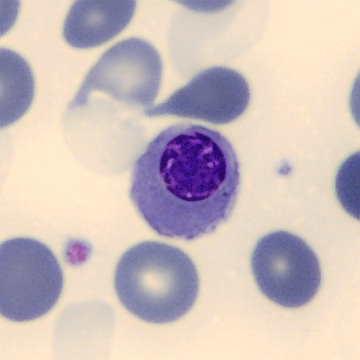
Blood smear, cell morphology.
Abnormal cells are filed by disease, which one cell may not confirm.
Classified as an erythroblast.